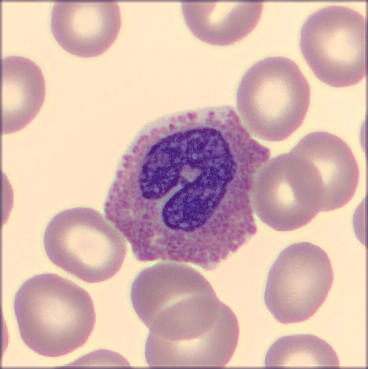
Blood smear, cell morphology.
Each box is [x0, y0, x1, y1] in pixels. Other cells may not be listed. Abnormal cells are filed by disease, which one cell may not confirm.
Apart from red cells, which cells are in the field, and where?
Eosinophil: [103, 105, 267, 270]